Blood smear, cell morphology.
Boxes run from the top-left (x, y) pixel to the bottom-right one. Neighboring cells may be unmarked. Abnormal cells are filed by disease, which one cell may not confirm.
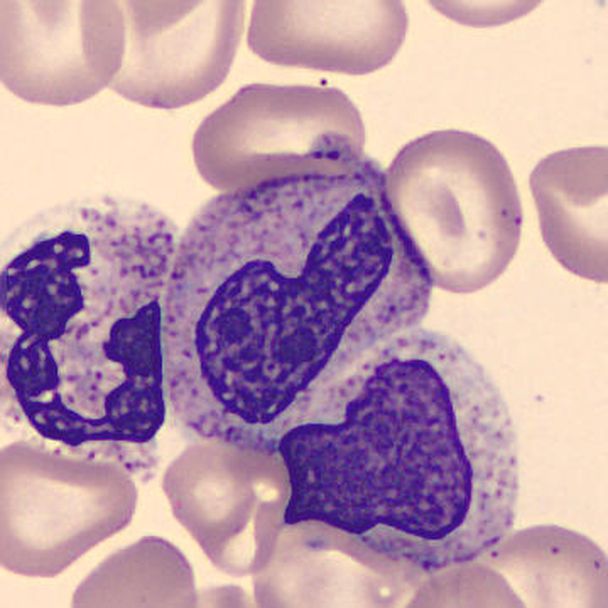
Neutrophil: (2, 194) to (164, 476)
Neutrophil: (164, 170) to (388, 422)
Metamyelocyte: (296, 334) to (520, 554)
3 cells are marked: neutrophil (2) and metamyelocyte (1).